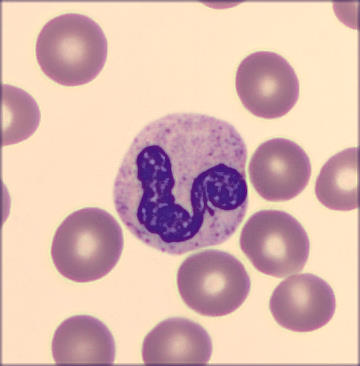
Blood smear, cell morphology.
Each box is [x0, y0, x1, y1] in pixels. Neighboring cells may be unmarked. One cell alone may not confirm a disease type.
Neutrophil: [111, 111, 250, 258]